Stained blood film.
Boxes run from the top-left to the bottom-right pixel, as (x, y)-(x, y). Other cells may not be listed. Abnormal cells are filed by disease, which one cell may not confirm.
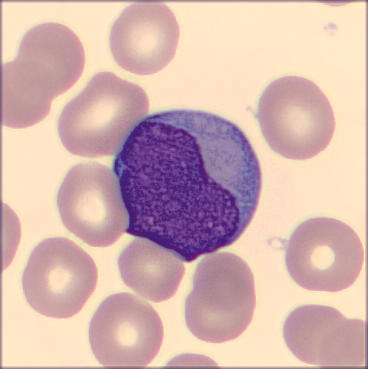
(111, 107)-(262, 261): myeloblast